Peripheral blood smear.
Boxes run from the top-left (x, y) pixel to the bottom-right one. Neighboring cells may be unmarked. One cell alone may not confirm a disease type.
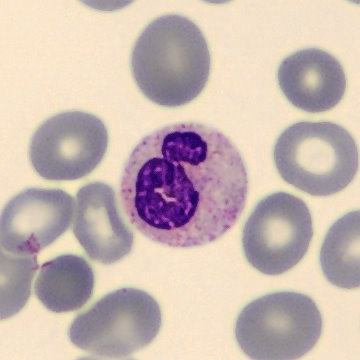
Neutrophil: (119, 119) to (251, 252)